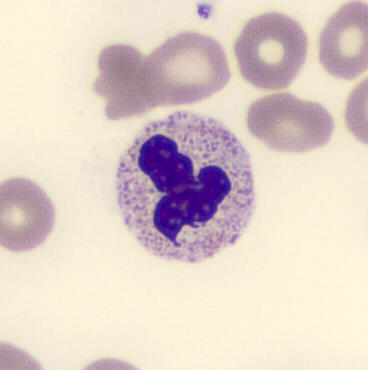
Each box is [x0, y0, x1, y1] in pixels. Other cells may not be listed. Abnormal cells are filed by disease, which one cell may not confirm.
Stained blood film.
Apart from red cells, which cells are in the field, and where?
Neutrophil: [114, 109, 258, 266]